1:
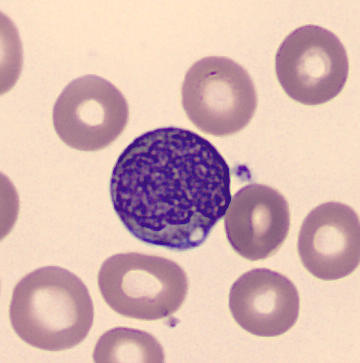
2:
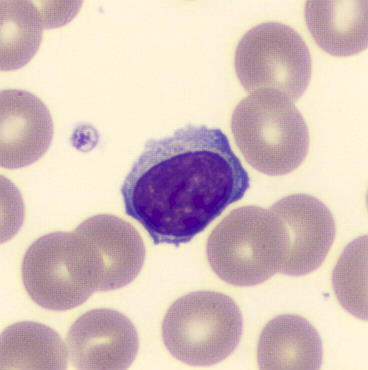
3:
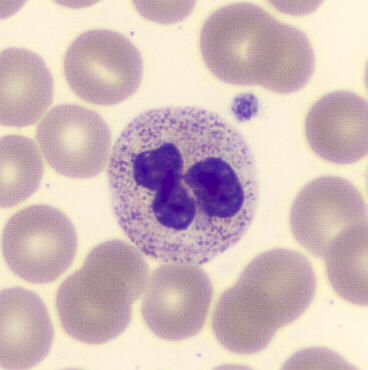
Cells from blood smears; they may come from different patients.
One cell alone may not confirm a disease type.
1: monoblast
2: lymphocyte
3: neutrophil